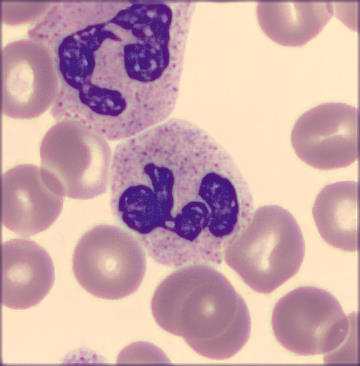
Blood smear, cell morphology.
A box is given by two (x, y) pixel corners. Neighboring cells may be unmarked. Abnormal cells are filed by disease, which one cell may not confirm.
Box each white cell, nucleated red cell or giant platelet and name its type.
Neutrophil: (29, 1)-(196, 140)
Neutrophil: (109, 118)-(252, 269)